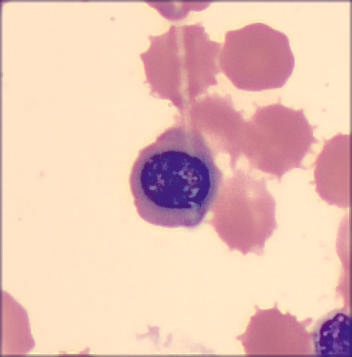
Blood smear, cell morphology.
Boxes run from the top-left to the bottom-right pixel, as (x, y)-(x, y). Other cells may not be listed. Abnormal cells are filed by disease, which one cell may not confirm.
Erythroblast: (128, 125)-(220, 231)